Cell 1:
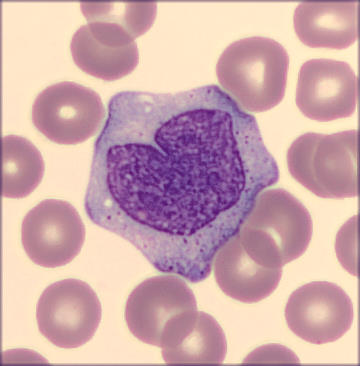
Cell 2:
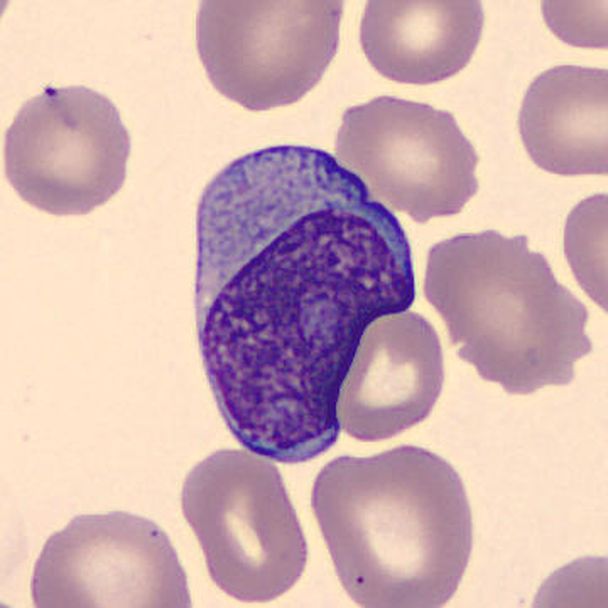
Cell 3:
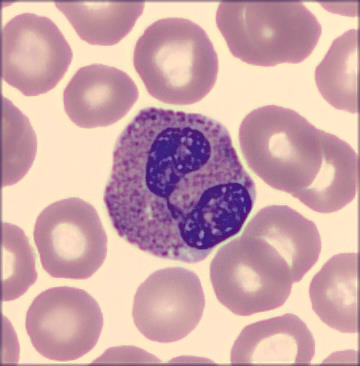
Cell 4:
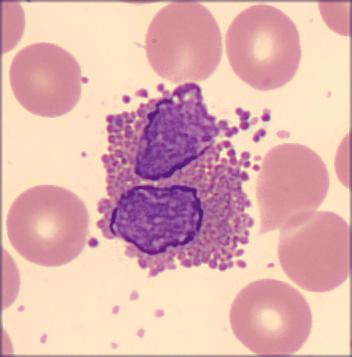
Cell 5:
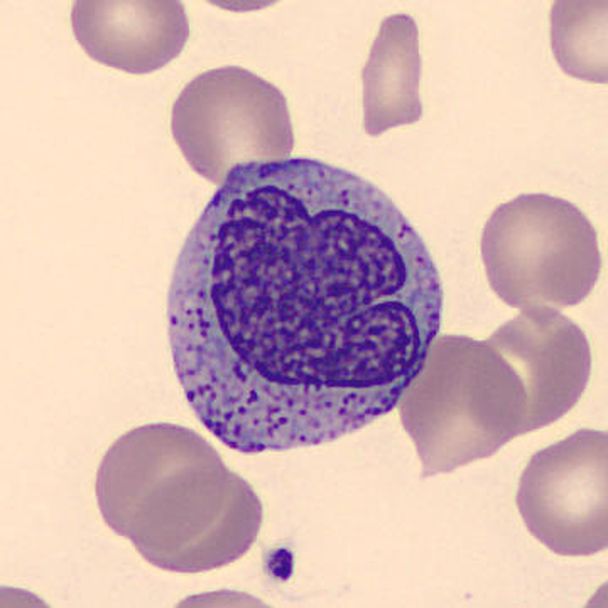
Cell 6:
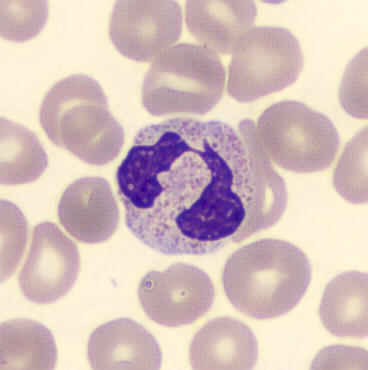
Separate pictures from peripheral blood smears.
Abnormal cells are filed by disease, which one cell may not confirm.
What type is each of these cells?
Cell 1: monocyte
Cell 2: myeloblast
Cell 3: eosinophil
Cell 4: eosinophil
Cell 5: monocyte
Cell 6: neutrophil